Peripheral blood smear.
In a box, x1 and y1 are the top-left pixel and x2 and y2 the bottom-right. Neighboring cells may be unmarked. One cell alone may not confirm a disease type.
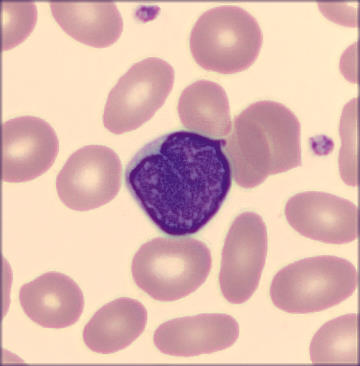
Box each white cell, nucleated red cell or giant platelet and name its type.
Lymphoblast: x1=124 y1=128 x2=232 y2=236